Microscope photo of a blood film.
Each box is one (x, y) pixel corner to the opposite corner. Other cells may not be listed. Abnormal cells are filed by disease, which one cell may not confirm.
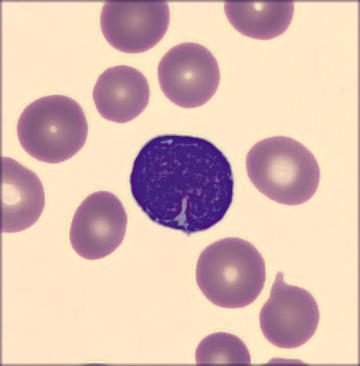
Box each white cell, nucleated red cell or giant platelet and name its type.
Follicular lymphoma cell: (127, 132) to (235, 235)